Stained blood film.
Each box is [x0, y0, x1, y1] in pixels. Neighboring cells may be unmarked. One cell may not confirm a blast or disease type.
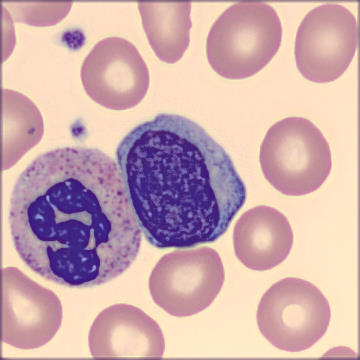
Chronic lymphocytic leukemia cell: [116, 112, 247, 250]